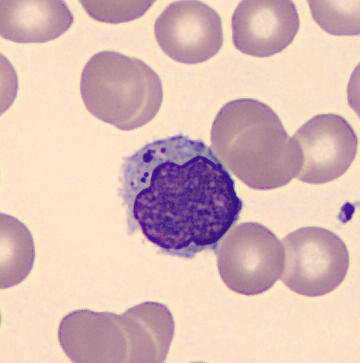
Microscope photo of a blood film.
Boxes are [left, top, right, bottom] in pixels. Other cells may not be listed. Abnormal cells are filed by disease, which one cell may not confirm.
[118, 133, 241, 259]: large granular lymphocyte